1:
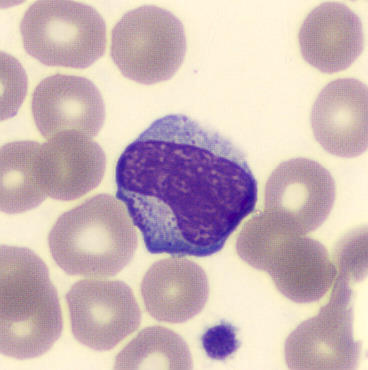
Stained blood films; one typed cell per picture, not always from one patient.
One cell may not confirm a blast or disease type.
Hyperbasophilic/activated lymphocyte.
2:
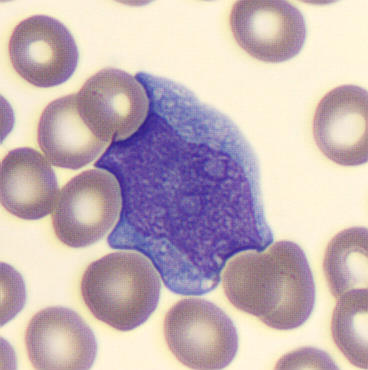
Undifferentiated blast.
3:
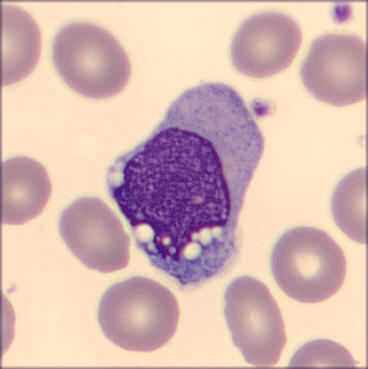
Monocyte.